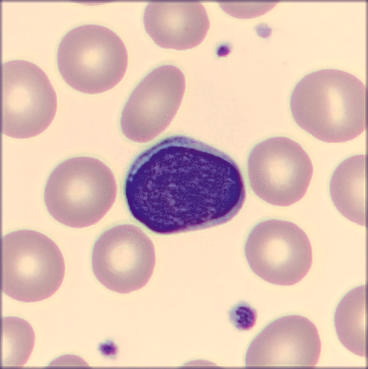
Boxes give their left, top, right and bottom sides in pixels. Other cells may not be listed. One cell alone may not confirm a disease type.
Stained blood film.
left=123, top=133, right=244, bottom=236: chronic lymphocytic leukemia cell